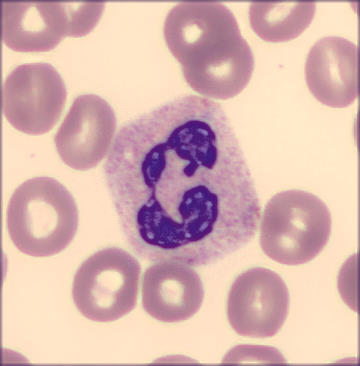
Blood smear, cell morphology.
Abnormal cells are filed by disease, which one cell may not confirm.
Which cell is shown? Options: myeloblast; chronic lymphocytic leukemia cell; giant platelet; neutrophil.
This is a neutrophil.